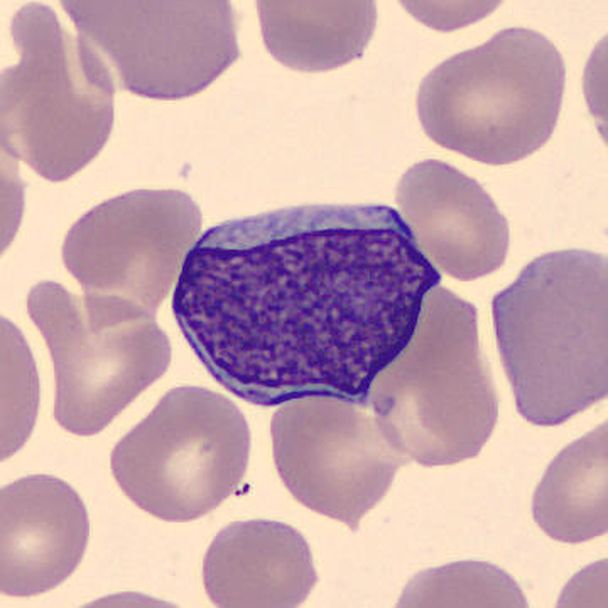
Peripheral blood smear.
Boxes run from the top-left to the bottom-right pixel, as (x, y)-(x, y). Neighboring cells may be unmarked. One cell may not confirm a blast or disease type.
(171, 199)-(438, 411): lymphocyte